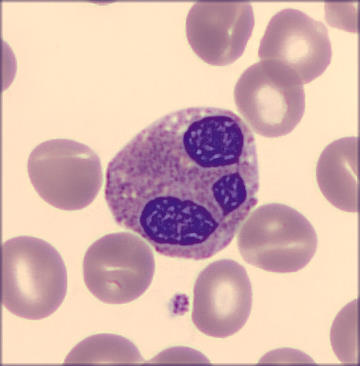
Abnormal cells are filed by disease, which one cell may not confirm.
Peripheral blood smear.
Cell type: eosinophil.